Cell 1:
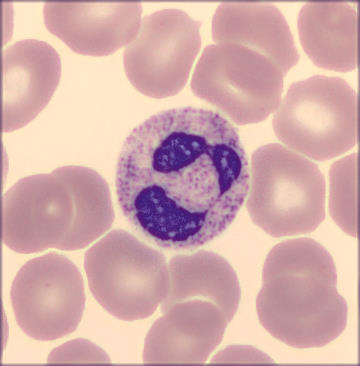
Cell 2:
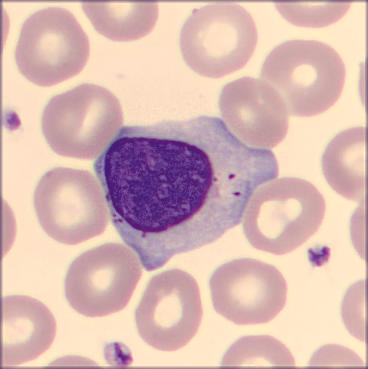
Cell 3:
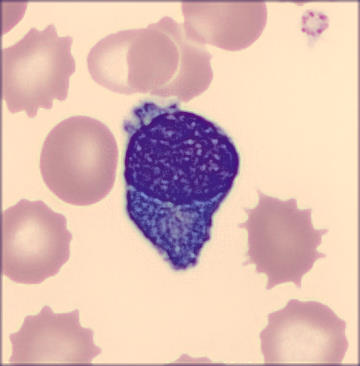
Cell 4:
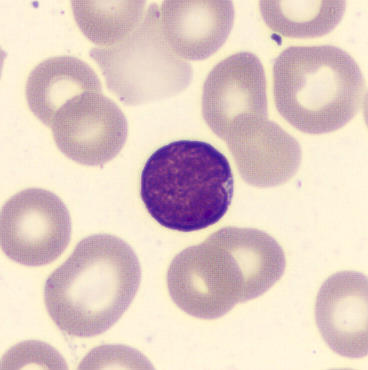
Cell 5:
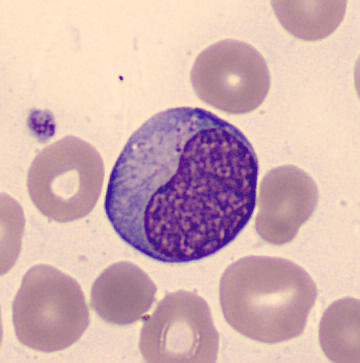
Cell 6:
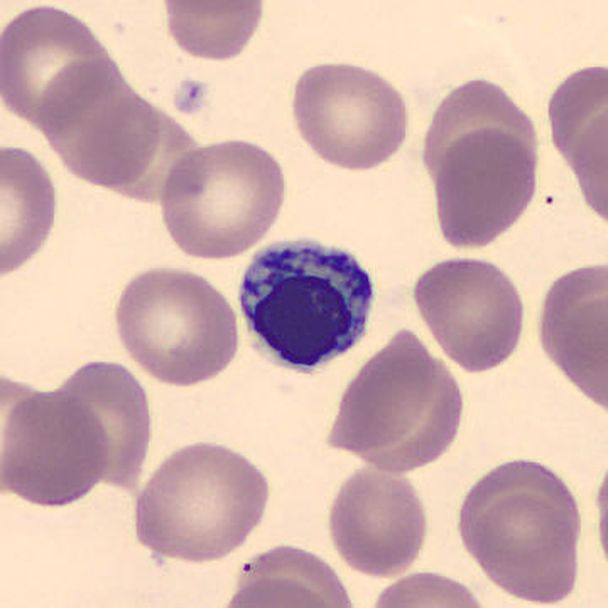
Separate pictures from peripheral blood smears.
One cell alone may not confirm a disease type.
Cell 1: neutrophil
Cell 2: large granular lymphocyte
Cell 3: hyperbasophilic/activated lymphocyte
Cell 4: mantle cell lymphoma cell
Cell 5: hyperbasophilic/activated lymphocyte
Cell 6: erythroblast